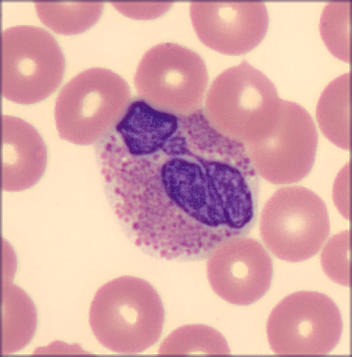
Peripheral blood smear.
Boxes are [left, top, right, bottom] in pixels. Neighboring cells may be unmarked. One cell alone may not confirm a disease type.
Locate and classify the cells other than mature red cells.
Eosinophil: [94, 99, 259, 262]